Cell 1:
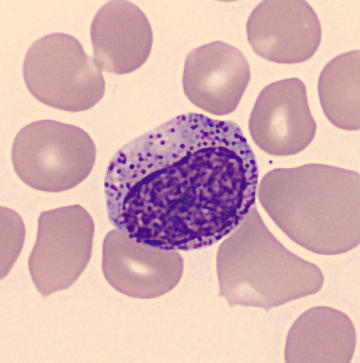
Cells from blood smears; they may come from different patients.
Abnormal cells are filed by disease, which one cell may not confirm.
Myelocyte.
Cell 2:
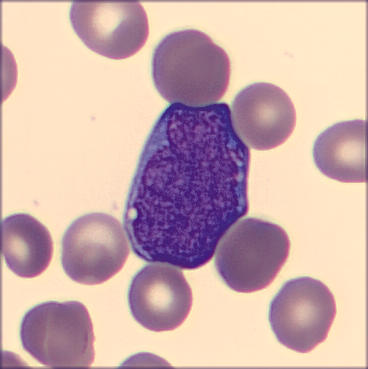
Lymphoblast.
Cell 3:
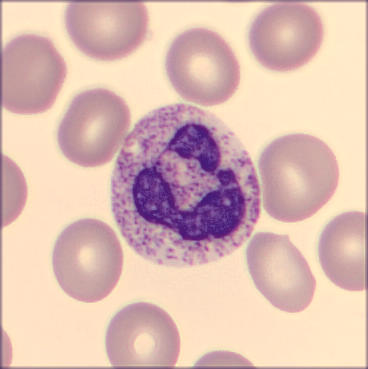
Neutrophil.
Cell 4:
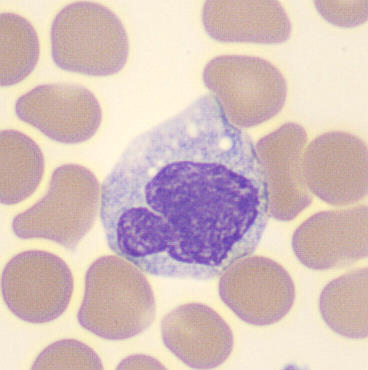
Monocyte.